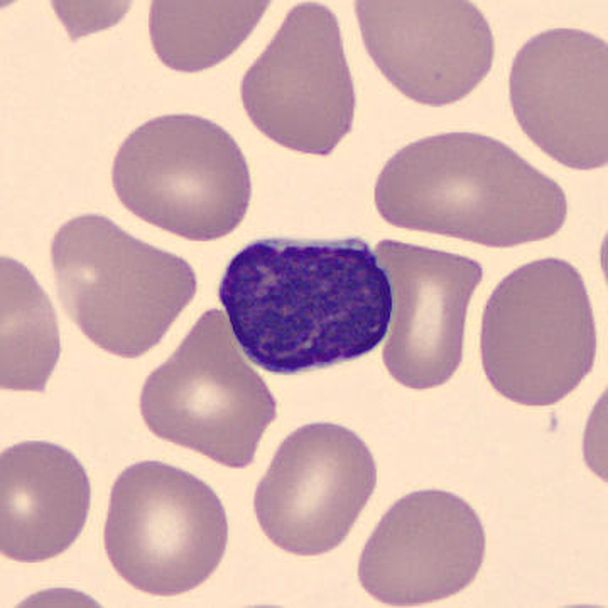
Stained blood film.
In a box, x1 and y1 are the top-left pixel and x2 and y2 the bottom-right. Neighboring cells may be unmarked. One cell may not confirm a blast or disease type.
Chronic lymphocytic leukemia cell: x1=216 y1=231 x2=396 y2=375